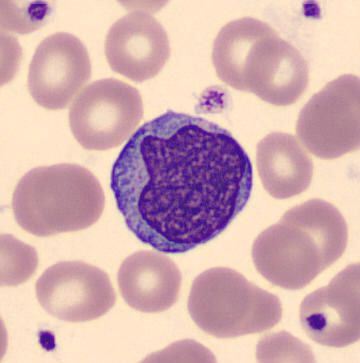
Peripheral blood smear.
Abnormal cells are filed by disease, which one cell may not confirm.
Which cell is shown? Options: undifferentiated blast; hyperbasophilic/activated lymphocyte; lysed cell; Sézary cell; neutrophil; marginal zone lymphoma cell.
Hyperbasophilic/activated lymphocyte.